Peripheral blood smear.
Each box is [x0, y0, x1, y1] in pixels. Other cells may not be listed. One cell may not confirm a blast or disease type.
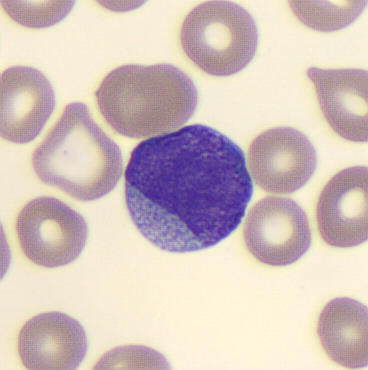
[122, 119, 256, 258]: myeloblast